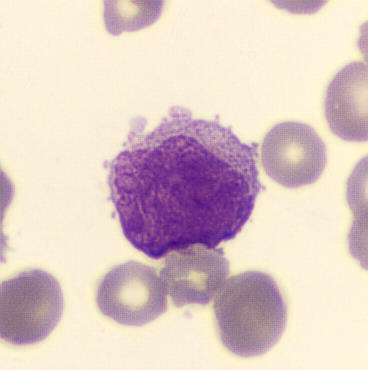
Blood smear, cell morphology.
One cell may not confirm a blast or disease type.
Acute promyelocytic leukemia (AML-M3) cell.